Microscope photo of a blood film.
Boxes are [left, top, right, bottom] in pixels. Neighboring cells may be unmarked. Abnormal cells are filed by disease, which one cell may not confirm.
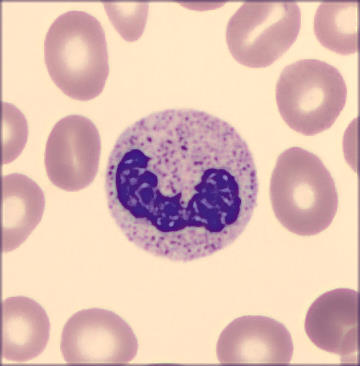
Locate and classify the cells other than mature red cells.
Neutrophil: [102, 106, 258, 264]